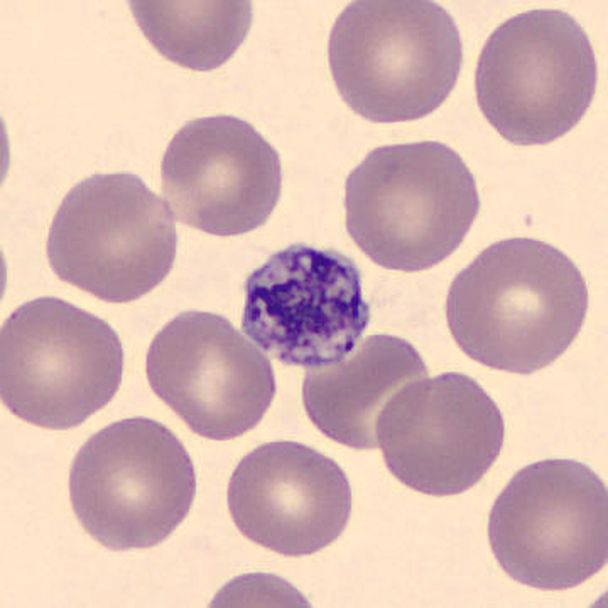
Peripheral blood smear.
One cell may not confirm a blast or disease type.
The cell is a giant platelet.